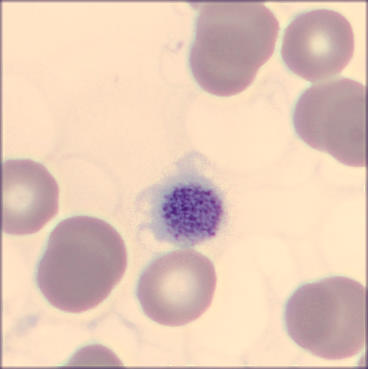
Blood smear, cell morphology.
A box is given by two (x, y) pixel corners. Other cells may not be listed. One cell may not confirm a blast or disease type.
Giant platelet: (149, 177)-(226, 246)